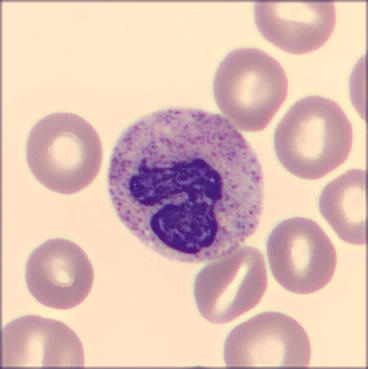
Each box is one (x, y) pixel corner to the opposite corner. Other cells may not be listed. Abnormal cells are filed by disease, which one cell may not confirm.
Blood smear, cell morphology.
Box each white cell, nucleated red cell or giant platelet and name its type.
Neutrophil: (105, 106) to (265, 265)